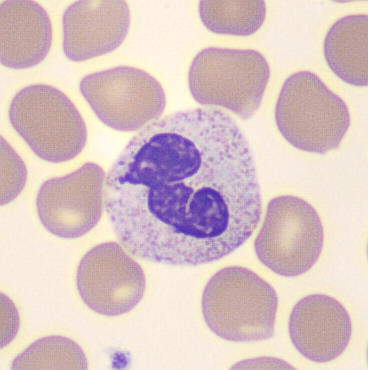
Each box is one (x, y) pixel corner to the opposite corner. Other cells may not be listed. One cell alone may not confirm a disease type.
Stained blood film.
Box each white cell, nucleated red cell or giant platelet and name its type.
Neutrophil: (101, 104) to (264, 270)